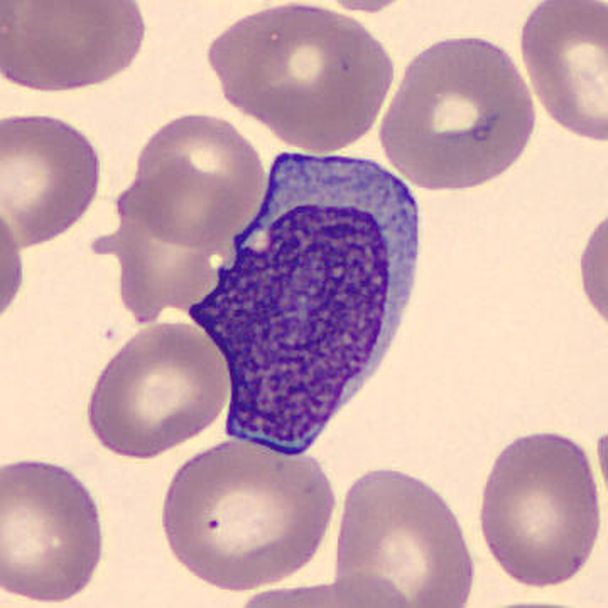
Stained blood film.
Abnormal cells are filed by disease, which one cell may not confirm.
Myeloblast.